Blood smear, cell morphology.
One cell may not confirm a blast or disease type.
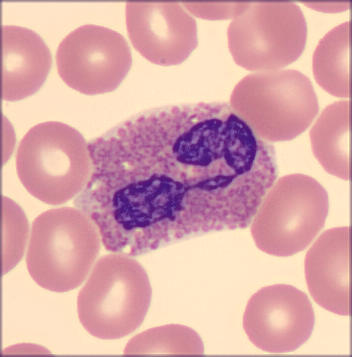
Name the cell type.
Eosinophil.